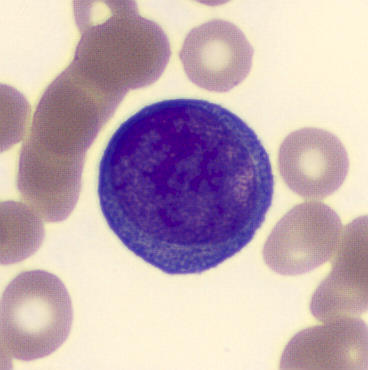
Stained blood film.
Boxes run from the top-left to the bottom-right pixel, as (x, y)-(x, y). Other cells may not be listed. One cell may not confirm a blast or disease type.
Monoblast: (93, 95)-(277, 278)